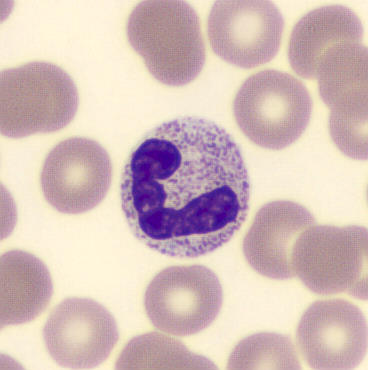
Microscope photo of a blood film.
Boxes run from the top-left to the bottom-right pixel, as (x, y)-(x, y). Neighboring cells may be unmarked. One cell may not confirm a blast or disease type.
Neutrophil: (117, 114)-(254, 261)